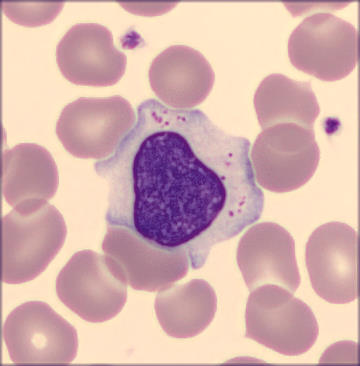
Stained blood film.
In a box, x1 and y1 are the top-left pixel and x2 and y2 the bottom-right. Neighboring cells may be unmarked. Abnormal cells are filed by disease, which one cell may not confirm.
x1=94 y1=98 x2=260 y2=289: large granular lymphocyte